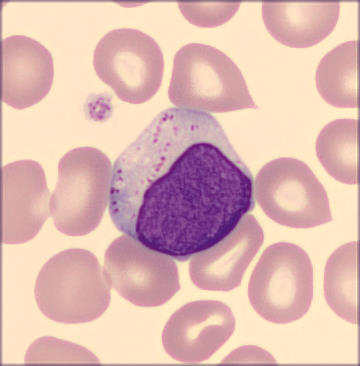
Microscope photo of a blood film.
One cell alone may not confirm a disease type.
Large granular lymphocyte.